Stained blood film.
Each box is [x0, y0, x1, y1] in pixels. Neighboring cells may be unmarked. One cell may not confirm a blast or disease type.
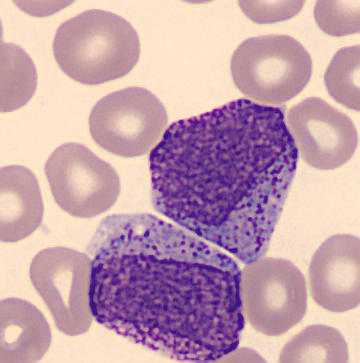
[84, 210, 245, 363]: promyelocyte
[147, 98, 299, 264]: promyelocyte